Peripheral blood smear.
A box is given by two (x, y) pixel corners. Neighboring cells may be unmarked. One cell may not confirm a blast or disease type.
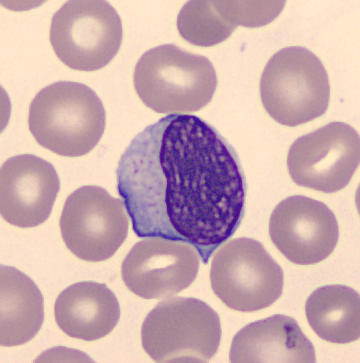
(113, 112)-(247, 263): hyperbasophilic/activated lymphocyte